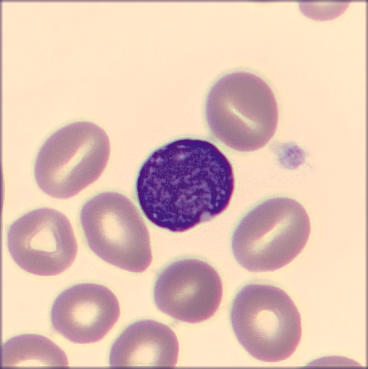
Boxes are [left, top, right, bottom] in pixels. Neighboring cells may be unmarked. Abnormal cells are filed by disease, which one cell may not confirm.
Blood smear, cell morphology.
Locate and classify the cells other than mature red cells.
Lymphoblast: [134, 134, 235, 231]